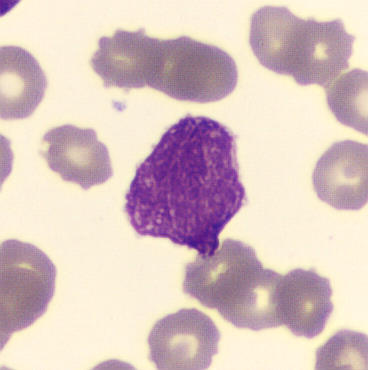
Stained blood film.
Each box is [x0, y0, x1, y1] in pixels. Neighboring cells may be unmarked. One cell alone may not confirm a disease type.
Acute promyelocytic leukemia (AML-M3) cell: [124, 113, 247, 253]